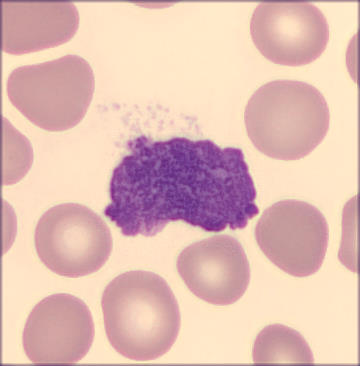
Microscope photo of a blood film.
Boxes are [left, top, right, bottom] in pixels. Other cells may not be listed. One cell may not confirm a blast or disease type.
[104, 117, 256, 237]: lysed cell